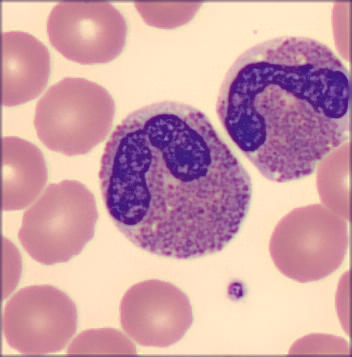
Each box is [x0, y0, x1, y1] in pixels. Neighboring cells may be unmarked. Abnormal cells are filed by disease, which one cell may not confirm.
Microscope photo of a blood film.
Eosinophil: [97, 98, 252, 261]
Eosinophil: [216, 34, 350, 185]